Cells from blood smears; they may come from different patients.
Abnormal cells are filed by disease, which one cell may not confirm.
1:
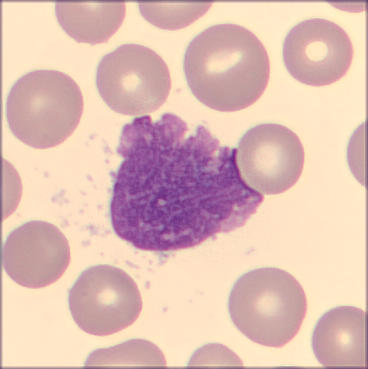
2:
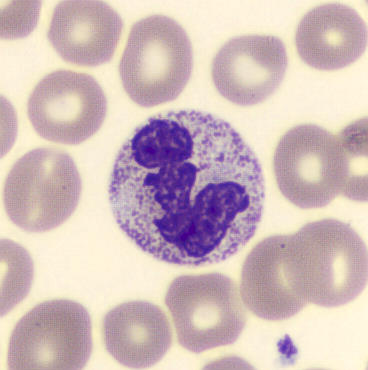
1: lysed cell
2: neutrophil